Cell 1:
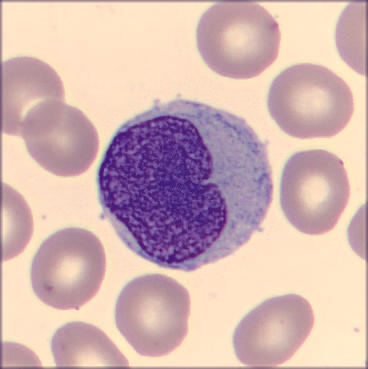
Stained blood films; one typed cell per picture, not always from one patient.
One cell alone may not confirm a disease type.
Monoblast.
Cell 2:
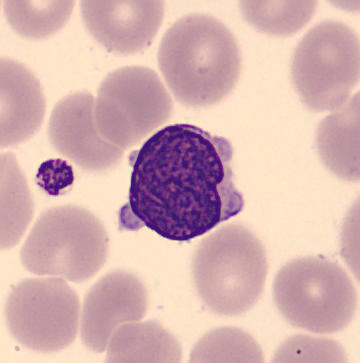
Sézary cell.